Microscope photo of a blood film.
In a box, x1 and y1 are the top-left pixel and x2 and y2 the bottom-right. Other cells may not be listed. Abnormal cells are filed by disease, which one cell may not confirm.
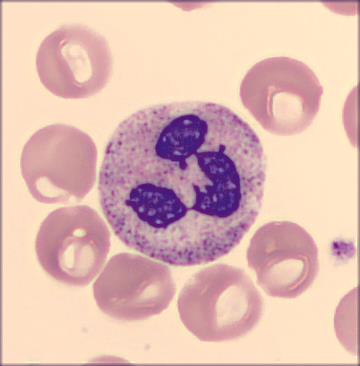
x1=96 y1=98 x2=267 y2=269: neutrophil